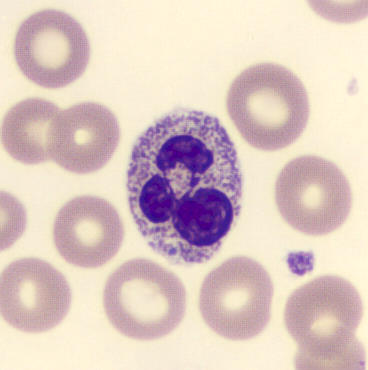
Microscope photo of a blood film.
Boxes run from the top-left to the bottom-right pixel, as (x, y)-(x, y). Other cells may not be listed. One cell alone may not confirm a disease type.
(123, 106)-(246, 266): neutrophil